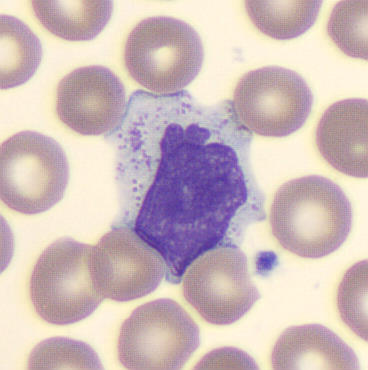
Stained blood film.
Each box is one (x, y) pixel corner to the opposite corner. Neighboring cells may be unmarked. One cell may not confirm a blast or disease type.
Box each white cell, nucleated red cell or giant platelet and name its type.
Large granular lymphocyte: (112, 85) to (264, 286)